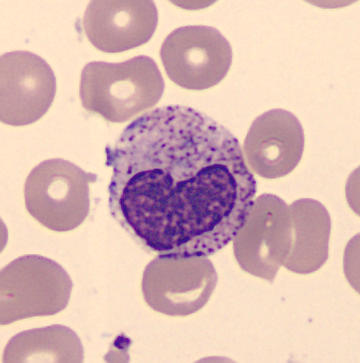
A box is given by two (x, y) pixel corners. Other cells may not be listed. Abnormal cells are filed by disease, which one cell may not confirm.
Microscope photo of a blood film.
Metamyelocyte: (104, 100)-(254, 259)